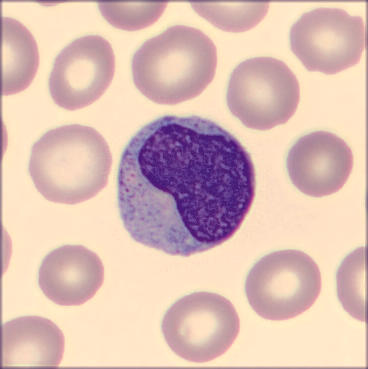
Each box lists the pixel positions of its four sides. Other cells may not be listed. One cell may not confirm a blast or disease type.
Stained blood film.
Large granular lymphocyte: left=113, top=113, right=257, bottom=259